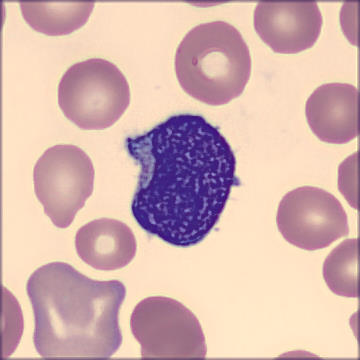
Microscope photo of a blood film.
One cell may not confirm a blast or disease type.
Lymphoblast.